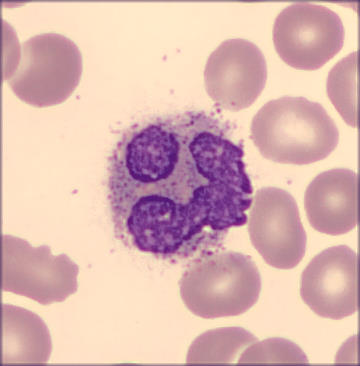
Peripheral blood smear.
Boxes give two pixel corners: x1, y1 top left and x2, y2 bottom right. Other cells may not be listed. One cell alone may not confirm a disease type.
Lysed cell: x1=102 y1=107 x2=253 y2=263